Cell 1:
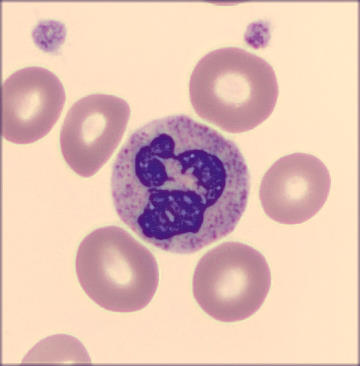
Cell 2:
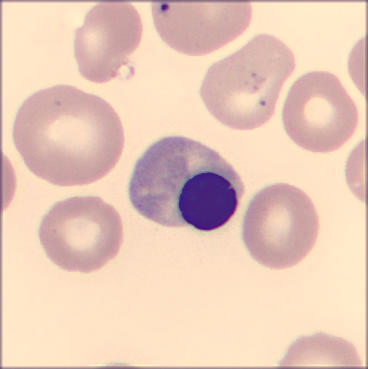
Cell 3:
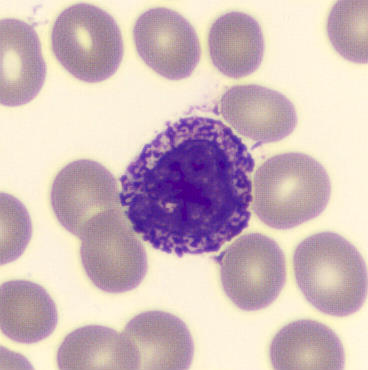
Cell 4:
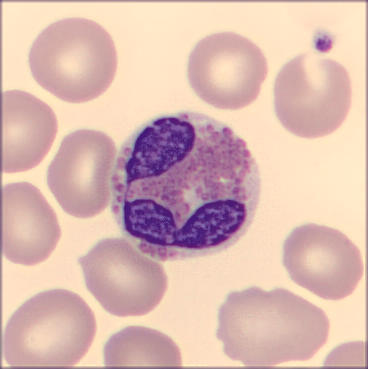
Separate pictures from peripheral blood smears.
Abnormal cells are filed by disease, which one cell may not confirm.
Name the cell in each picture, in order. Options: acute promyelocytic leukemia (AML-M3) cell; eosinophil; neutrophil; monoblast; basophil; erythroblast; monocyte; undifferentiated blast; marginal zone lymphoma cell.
Cell 1: neutrophil
Cell 2: erythroblast
Cell 3: basophil
Cell 4: eosinophil